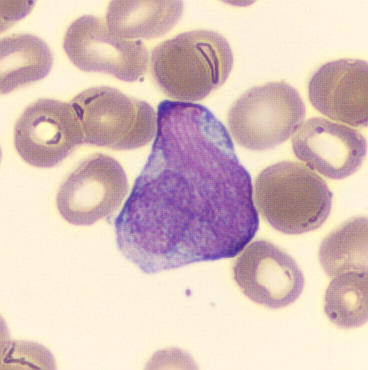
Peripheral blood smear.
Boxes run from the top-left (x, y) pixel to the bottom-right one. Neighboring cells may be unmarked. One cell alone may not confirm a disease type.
(109, 95) to (262, 277): acute promyelocytic leukemia (AML-M3) cell